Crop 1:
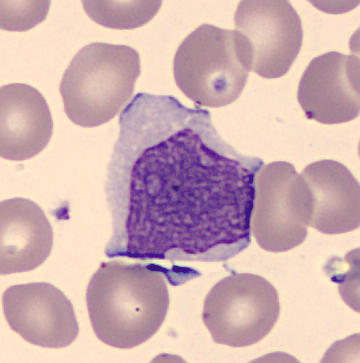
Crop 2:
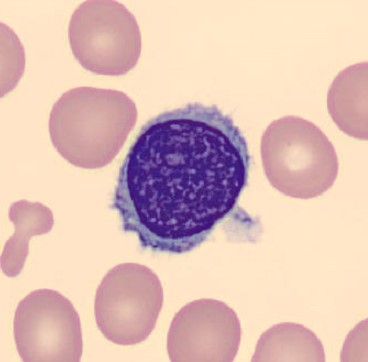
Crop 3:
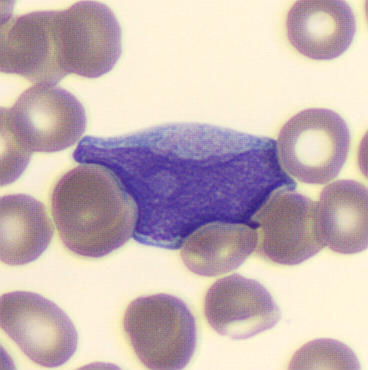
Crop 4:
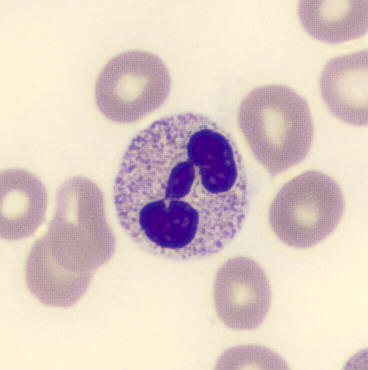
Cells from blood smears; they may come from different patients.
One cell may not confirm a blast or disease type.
Crop 1: mantle cell lymphoma cell
Crop 2: mantle cell lymphoma cell
Crop 3: myeloblast
Crop 4: neutrophil